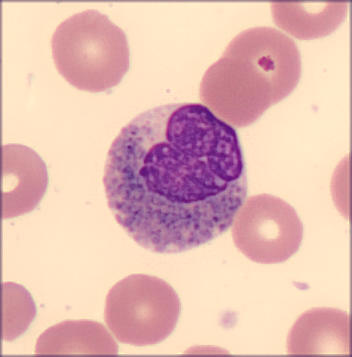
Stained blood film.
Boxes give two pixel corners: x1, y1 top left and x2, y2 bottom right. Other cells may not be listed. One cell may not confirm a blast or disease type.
x1=101 y1=100 x2=248 y2=254: eosinophil